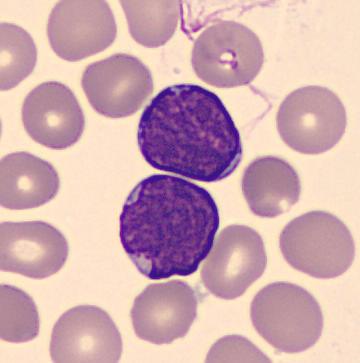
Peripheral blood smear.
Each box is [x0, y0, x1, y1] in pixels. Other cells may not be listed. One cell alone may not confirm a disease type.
Lymphoblast: [118, 172, 219, 280]
Lymphoblast: [135, 80, 243, 184]